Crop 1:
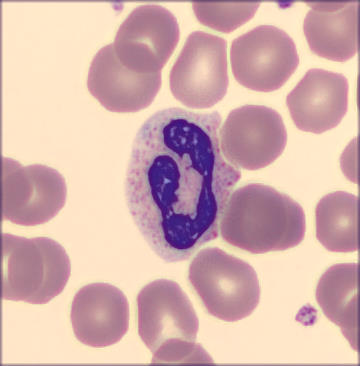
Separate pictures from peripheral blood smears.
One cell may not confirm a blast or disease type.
Neutrophil.
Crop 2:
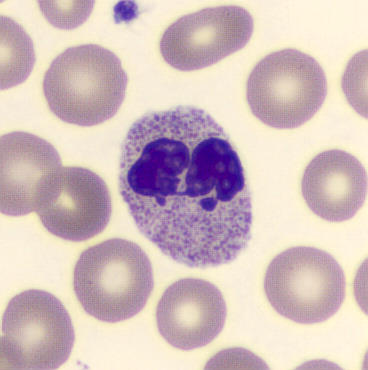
Neutrophil.